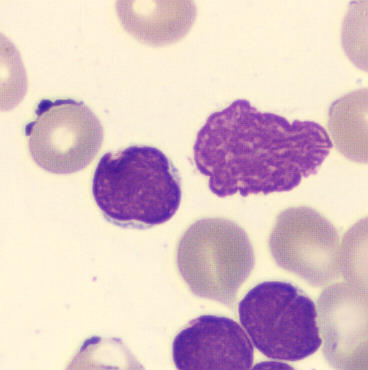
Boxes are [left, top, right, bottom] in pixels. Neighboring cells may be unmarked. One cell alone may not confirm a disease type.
Peripheral blood smear.
3 cells are marked: follicular lymphoma cell (2) and lysed cell (1).
Follicular lymphoma cell: [90, 142, 183, 231]
Lysed cell: [193, 78, 343, 209]
Follicular lymphoma cell: [232, 267, 324, 364]